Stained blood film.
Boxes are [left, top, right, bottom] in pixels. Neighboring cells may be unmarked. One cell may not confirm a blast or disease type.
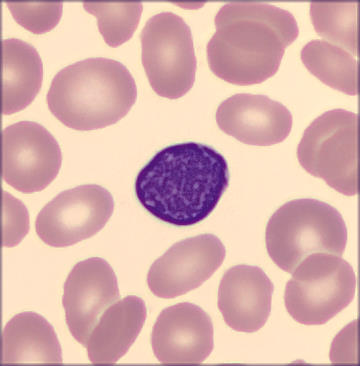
[133, 139, 231, 227]: lymphoblast